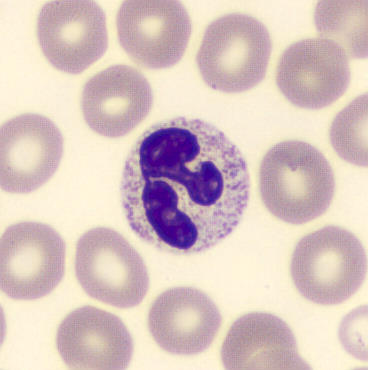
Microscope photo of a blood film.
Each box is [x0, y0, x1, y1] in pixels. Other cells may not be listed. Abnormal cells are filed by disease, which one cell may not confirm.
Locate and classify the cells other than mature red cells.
Neutrophil: [119, 115, 252, 257]